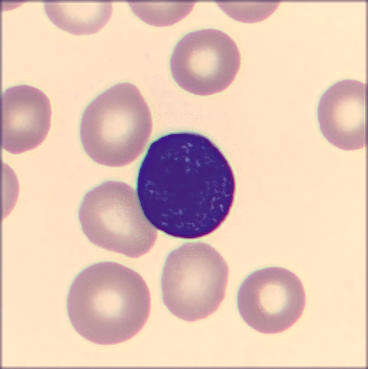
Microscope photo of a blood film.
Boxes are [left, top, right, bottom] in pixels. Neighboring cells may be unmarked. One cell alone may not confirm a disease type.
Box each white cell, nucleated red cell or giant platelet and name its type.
Lymphoblast: [135, 128, 236, 239]